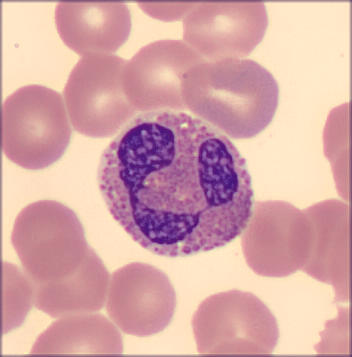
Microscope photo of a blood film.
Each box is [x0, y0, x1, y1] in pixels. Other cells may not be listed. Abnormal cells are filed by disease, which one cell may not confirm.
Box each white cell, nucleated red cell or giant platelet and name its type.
Eosinophil: [96, 109, 254, 258]